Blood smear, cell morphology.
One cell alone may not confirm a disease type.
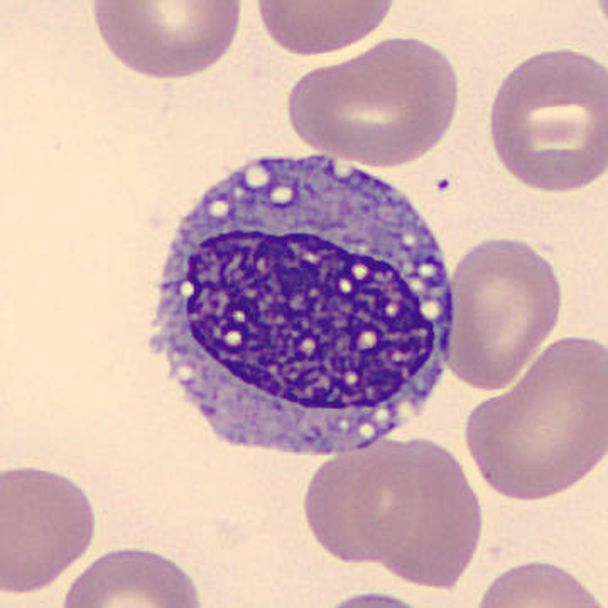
Classified as a monoblast.